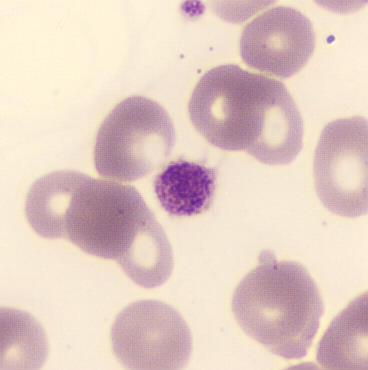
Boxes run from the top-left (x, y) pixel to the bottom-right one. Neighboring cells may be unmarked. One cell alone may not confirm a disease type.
Peripheral blood smear.
Giant platelet: (153, 159) to (217, 216)